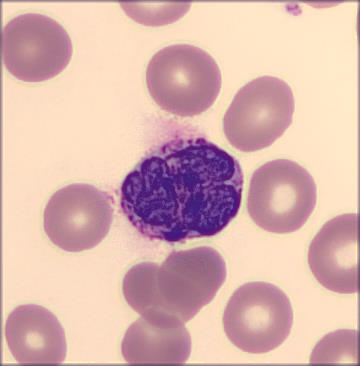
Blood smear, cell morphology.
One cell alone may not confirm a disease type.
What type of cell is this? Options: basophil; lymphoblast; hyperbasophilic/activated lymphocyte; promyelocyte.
Basophil.